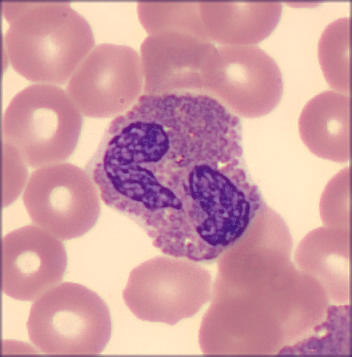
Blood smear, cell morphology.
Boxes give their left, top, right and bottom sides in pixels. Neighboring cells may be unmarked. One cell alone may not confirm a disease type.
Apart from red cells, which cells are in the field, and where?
Eosinophil: left=89, top=91, right=259, bottom=263
Eosinophil: left=263, top=303, right=349, bottom=357